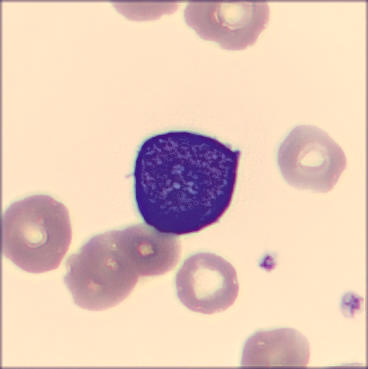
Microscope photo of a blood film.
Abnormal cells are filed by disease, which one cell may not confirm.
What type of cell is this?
Lymphoblast.